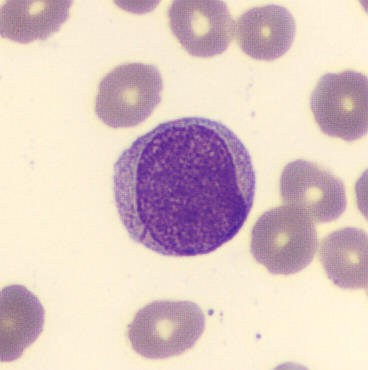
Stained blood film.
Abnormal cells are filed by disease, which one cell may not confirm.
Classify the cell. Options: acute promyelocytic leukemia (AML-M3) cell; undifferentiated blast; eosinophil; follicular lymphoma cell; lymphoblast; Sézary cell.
The cell is an acute promyelocytic leukemia (AML-M3) cell.